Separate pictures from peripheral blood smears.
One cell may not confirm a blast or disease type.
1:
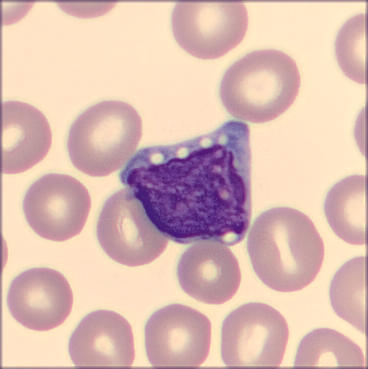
Chronic lymphocytic leukemia cell.
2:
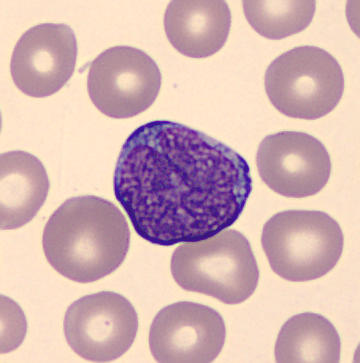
Lymphoblast.
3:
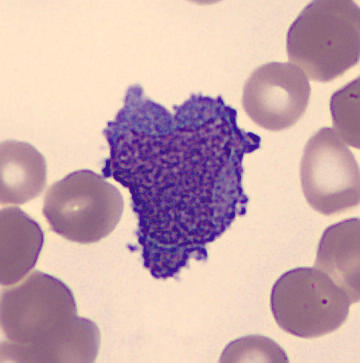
Acute promyelocytic leukemia (AML-M3) cell.